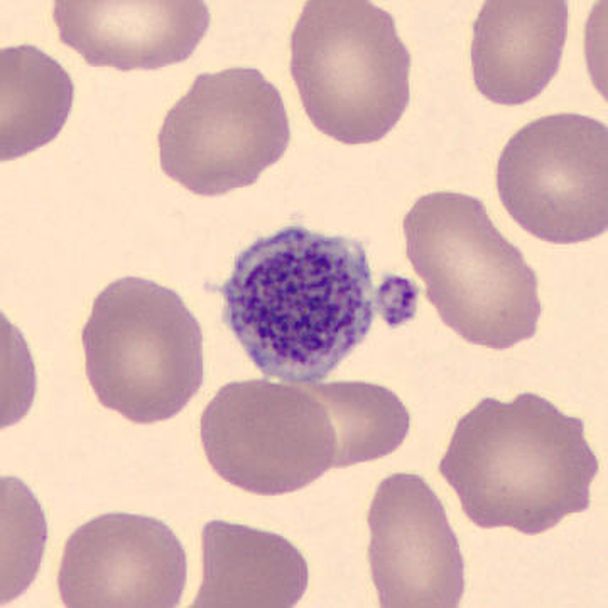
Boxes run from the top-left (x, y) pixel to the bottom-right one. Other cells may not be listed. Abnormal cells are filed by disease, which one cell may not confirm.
Microscope photo of a blood film.
Giant platelet: (221, 222) to (374, 383)